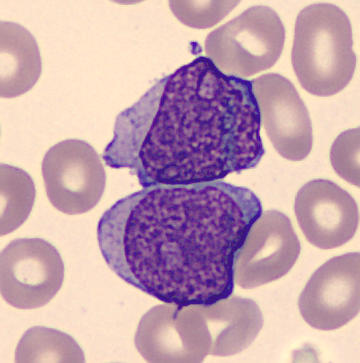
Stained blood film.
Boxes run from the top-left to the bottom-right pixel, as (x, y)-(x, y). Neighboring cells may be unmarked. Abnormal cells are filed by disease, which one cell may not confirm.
Lymphoblast: (94, 182)-(263, 305)
Lymphoblast: (104, 55)-(266, 192)